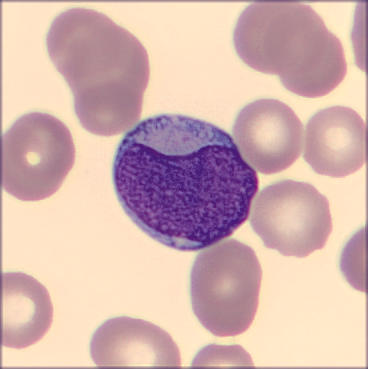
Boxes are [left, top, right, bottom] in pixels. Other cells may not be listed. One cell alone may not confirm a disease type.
Microscope photo of a blood film.
[109, 110, 258, 253]: myeloblast